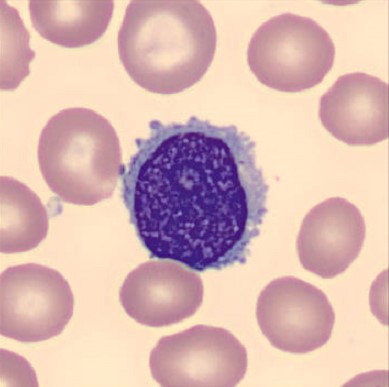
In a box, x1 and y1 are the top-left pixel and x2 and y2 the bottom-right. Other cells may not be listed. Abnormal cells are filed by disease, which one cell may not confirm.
Stained blood film.
Mantle cell lymphoma cell: x1=121 y1=115 x2=270 y2=275